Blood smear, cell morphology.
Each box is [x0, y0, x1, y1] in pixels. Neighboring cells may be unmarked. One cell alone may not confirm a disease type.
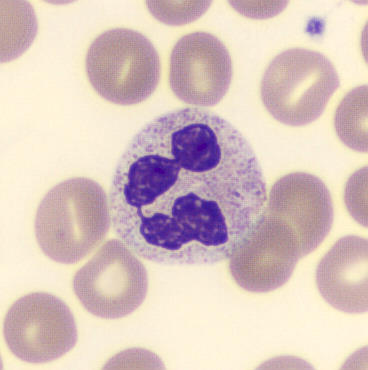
Neutrophil: [107, 106, 267, 268]